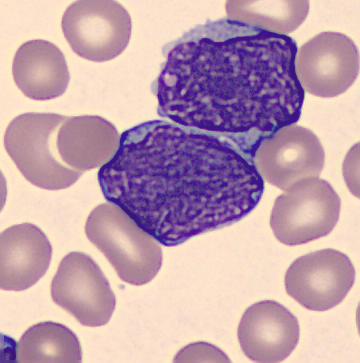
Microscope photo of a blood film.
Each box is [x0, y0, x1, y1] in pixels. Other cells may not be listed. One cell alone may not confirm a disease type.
[96, 117, 265, 247]: lymphoblast
[150, 13, 304, 144]: lymphoblast